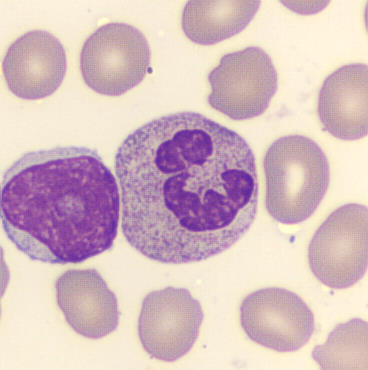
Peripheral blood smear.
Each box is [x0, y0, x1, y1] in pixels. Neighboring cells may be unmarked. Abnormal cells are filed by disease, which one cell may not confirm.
Neutrophil: [113, 108, 261, 267]